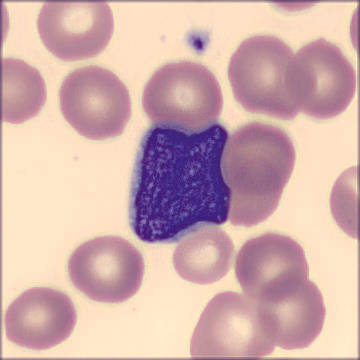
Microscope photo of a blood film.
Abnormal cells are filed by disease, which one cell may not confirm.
Classified as a lymphoblast.